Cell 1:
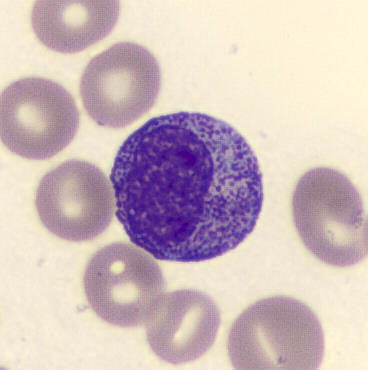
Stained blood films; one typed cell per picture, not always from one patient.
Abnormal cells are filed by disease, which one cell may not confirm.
Promyelocyte.
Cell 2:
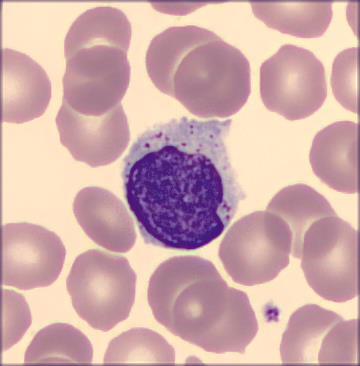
Large granular lymphocyte.
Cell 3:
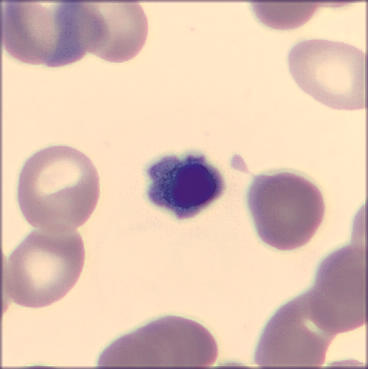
Erythroblast.